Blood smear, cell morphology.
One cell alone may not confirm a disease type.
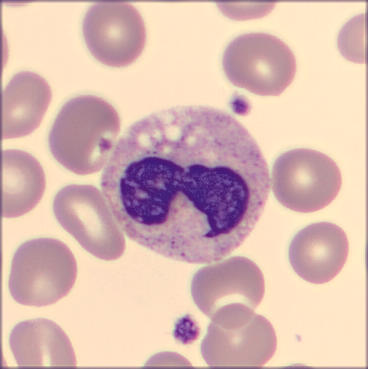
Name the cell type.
Neutrophil.